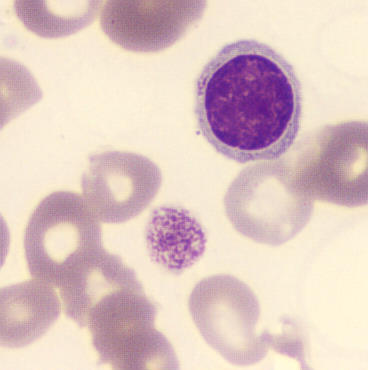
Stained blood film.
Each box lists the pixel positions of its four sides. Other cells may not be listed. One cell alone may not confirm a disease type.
Giant platelet: left=116, top=188, right=228, bottom=317